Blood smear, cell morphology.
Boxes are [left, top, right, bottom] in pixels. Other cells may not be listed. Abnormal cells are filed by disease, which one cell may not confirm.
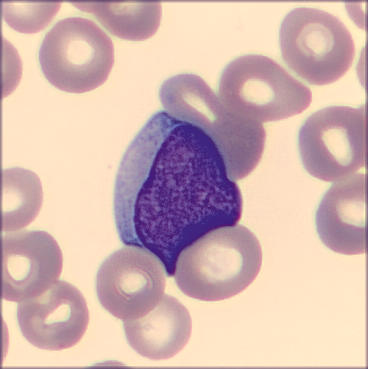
Undifferentiated blast: [110, 105, 241, 273]